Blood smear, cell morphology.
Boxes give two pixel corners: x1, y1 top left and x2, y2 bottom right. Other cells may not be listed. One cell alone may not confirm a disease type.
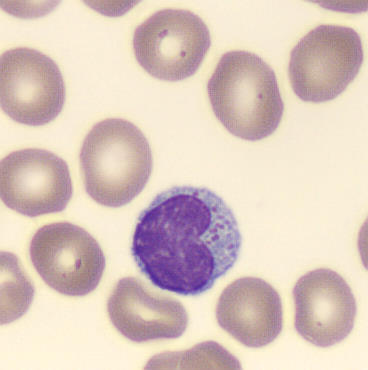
x1=129 y1=180 x2=244 y2=297: large granular lymphocyte